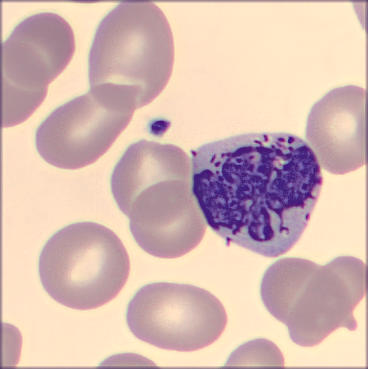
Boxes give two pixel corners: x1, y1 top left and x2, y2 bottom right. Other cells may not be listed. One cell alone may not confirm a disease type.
Microscope photo of a blood film.
Basophil: x1=189 y1=128 x2=323 y2=258